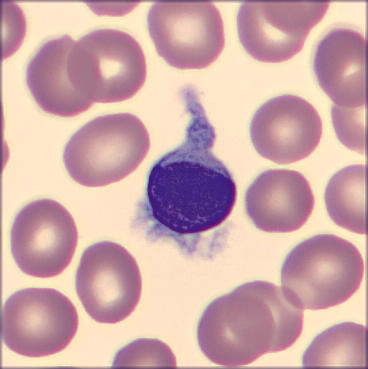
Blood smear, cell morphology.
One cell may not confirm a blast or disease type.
Lymphocyte.